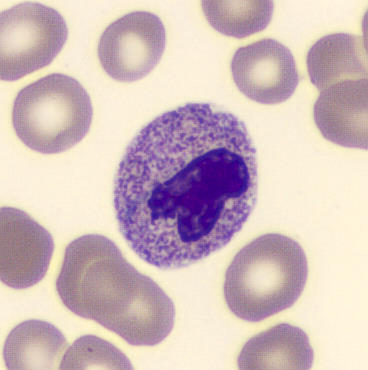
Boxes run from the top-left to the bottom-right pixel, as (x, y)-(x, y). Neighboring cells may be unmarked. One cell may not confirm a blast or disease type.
Stained blood film.
(110, 100)-(262, 271): neutrophil